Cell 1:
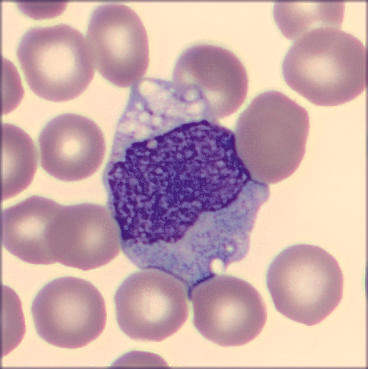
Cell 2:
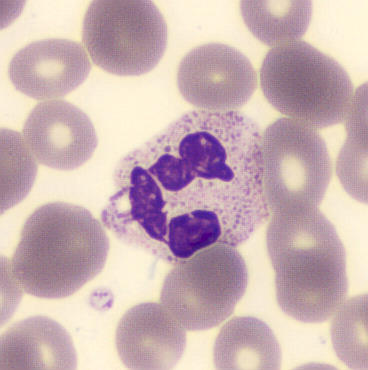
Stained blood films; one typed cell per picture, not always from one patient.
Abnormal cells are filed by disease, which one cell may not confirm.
Cell 1: monocyte
Cell 2: neutrophil